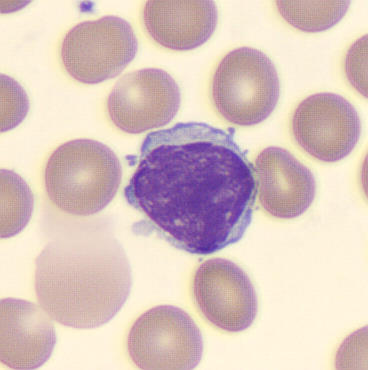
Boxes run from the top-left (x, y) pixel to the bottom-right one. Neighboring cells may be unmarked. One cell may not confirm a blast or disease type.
Stained blood film.
Chronic lymphocytic leukemia cell: (122, 117) to (261, 259)